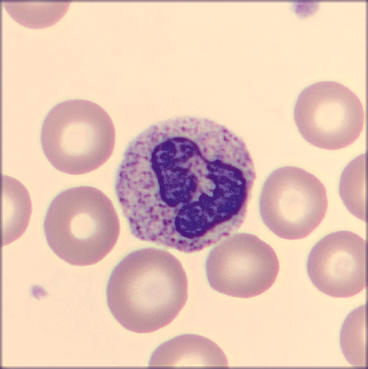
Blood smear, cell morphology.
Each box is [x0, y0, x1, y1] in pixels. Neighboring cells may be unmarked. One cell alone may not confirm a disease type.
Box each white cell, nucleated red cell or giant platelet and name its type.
Neutrophil: [114, 112, 254, 254]